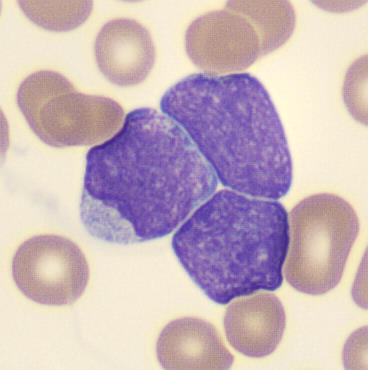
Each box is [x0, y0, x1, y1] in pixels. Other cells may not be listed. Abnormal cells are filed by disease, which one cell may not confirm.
Stained blood film.
Undifferentiated blast: [77, 104, 210, 250]
Undifferentiated blast: [160, 62, 295, 224]
Undifferentiated blast: [170, 188, 293, 305]
3 cells are marked: undifferentiated blast (3).